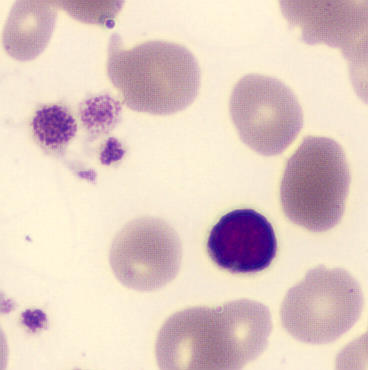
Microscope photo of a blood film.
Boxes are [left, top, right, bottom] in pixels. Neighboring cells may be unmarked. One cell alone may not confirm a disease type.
[2, 89, 80, 160]: giant platelet